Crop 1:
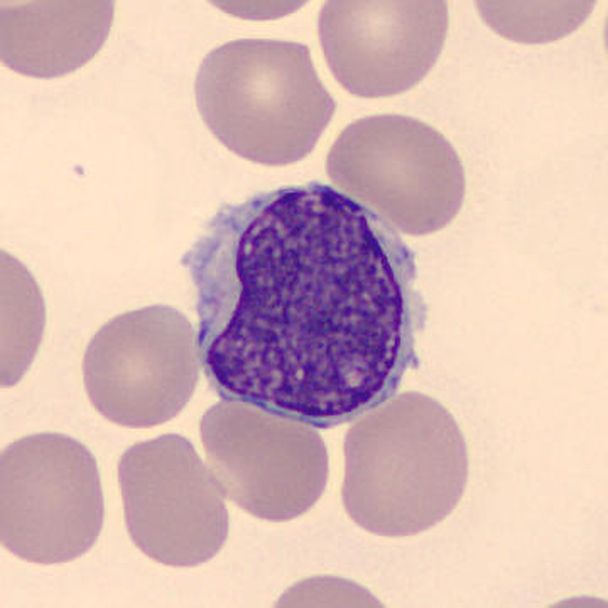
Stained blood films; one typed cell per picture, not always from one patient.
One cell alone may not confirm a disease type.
Marginal zone lymphoma cell.
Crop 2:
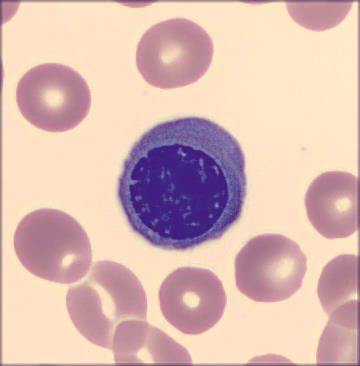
Erythroblast.